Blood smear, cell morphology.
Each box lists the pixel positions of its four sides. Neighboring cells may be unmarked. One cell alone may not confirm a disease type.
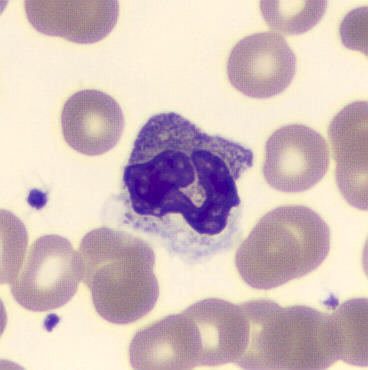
left=119, top=110, right=255, bottom=265: neutrophil